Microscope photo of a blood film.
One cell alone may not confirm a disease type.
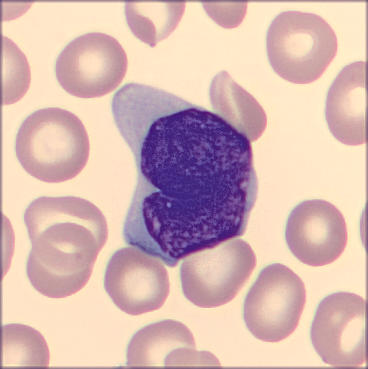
This is a Sézary cell.